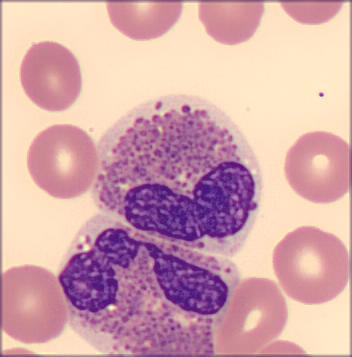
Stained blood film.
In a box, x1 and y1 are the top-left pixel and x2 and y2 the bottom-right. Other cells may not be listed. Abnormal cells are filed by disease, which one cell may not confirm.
x1=56 y1=212 x2=238 y2=357: eosinophil
x1=91 y1=92 x2=264 y2=258: eosinophil